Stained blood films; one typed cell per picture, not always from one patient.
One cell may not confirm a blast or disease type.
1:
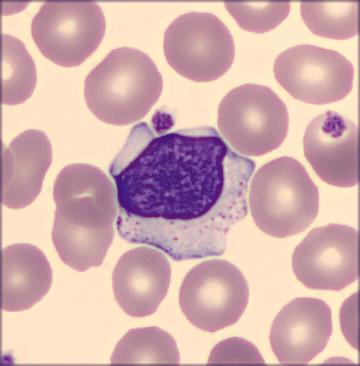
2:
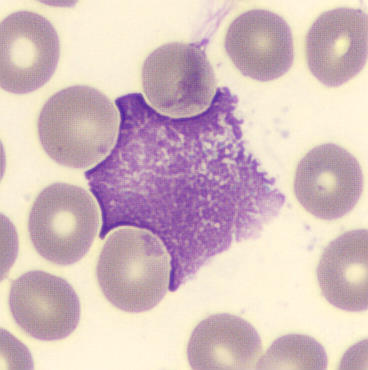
1: large granular lymphocyte
2: lysed cell